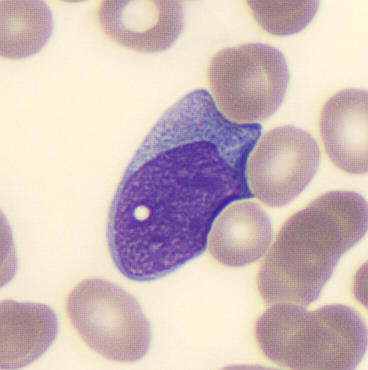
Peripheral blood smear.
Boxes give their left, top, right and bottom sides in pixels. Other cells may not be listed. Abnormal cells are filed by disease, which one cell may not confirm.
Myeloblast: left=76, top=81, right=311, bottom=323